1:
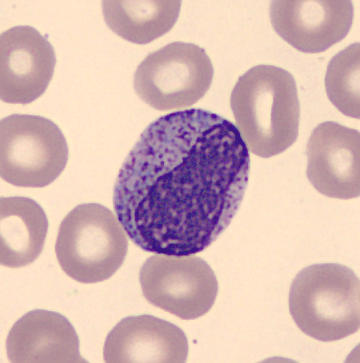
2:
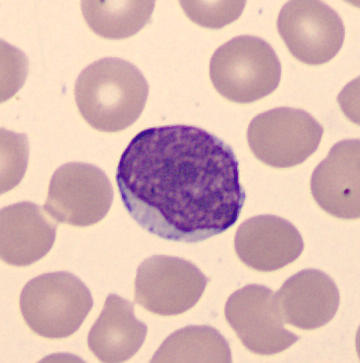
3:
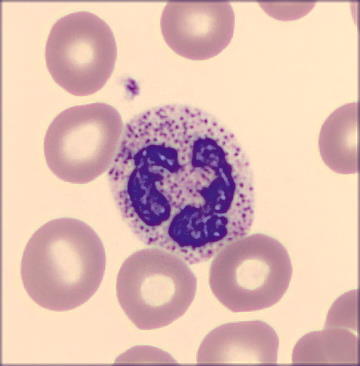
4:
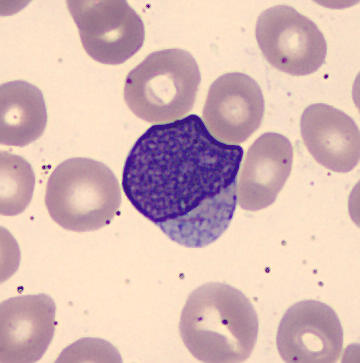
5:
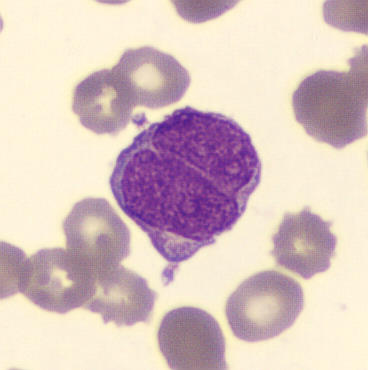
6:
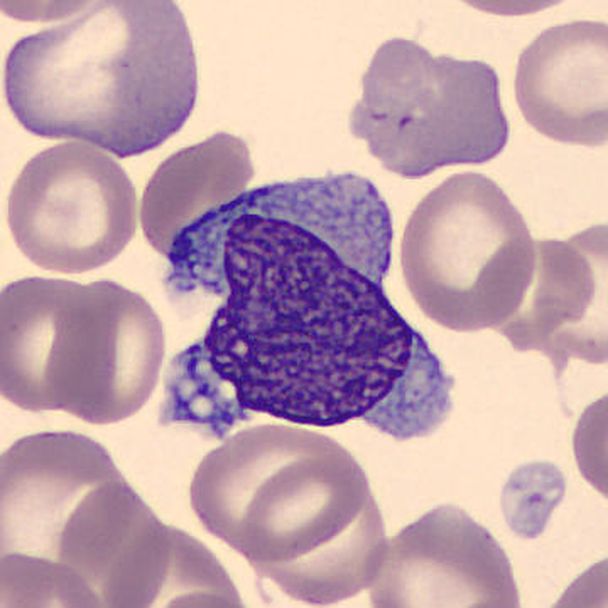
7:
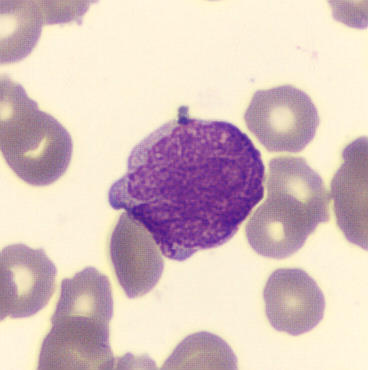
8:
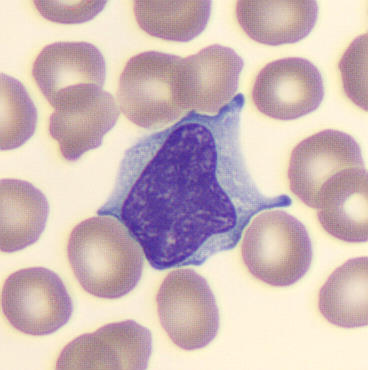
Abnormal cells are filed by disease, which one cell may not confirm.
Separate pictures from peripheral blood smears.
1: myelocyte
2: mantle cell lymphoma cell
3: neutrophil
4: myeloblast
5: acute promyelocytic leukemia (AML-M3) cell
6: monoblast
7: acute promyelocytic leukemia (AML-M3) cell
8: hyperbasophilic/activated lymphocyte